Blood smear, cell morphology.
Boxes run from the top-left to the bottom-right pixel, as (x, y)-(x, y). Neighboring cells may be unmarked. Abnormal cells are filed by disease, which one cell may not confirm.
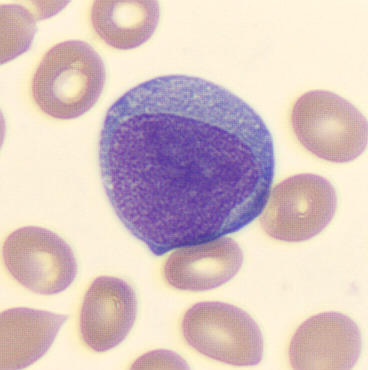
(95, 69)-(275, 257): myeloblast